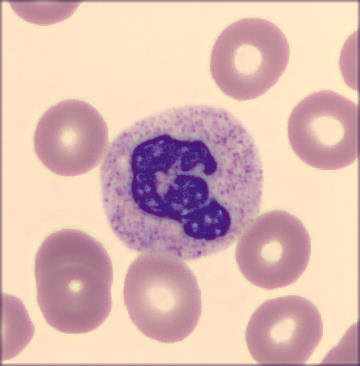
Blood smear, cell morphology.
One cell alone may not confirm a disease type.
Neutrophil.